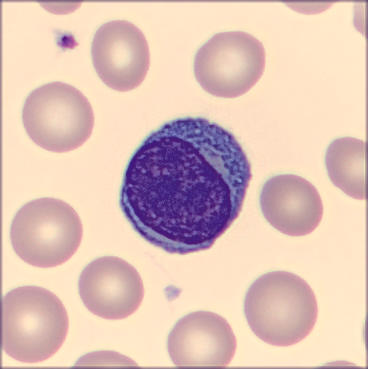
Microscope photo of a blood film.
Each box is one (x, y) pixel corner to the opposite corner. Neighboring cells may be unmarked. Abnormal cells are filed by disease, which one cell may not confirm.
Chronic lymphocytic leukemia cell: (117, 115) to (253, 257)